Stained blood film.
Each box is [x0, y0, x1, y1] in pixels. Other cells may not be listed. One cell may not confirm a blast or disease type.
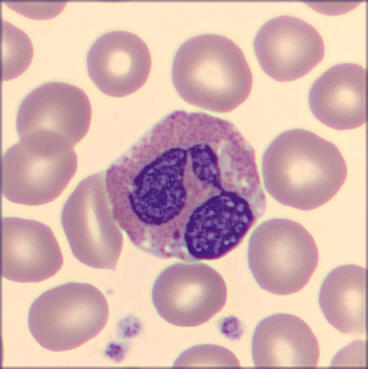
[105, 107, 265, 260]: eosinophil